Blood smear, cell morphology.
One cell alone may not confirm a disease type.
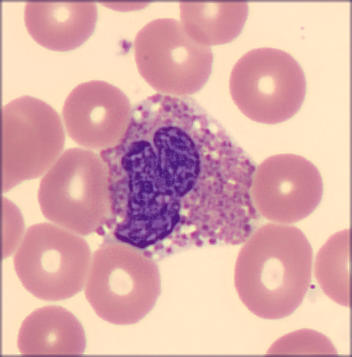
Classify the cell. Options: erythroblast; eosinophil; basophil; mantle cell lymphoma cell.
Eosinophil.